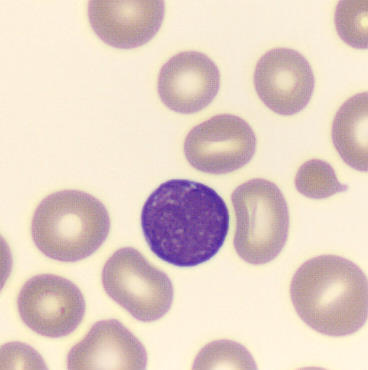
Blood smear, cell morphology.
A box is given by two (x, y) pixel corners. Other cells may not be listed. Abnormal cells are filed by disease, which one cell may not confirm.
Follicular lymphoma cell: (138, 175)-(232, 268)